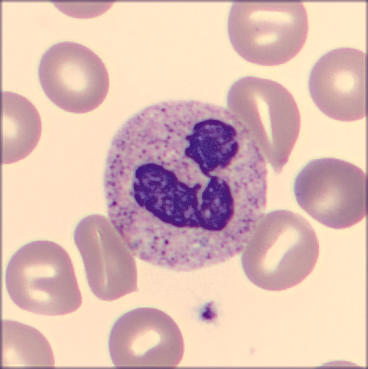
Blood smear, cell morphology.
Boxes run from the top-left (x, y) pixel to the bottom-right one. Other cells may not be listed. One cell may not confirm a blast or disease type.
Neutrophil: (101, 98) to (267, 273)